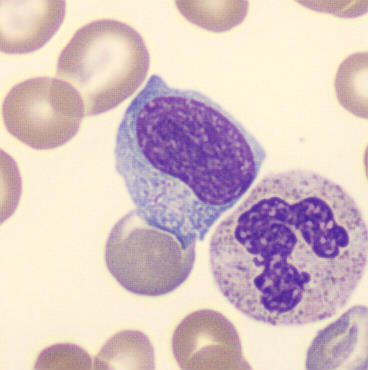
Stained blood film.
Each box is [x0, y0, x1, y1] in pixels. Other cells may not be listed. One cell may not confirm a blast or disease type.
[111, 75, 265, 246]: hyperbasophilic/activated lymphocyte
[202, 174, 357, 326]: neutrophil